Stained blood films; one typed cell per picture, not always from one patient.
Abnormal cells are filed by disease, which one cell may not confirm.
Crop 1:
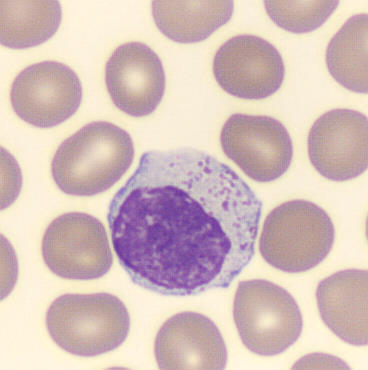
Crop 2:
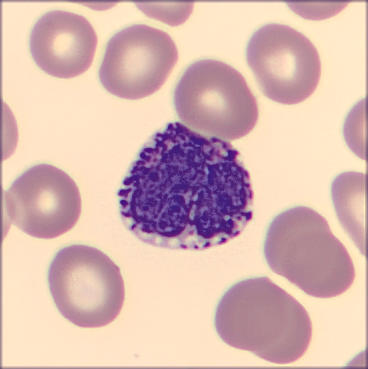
Crop 1: large granular lymphocyte
Crop 2: basophil